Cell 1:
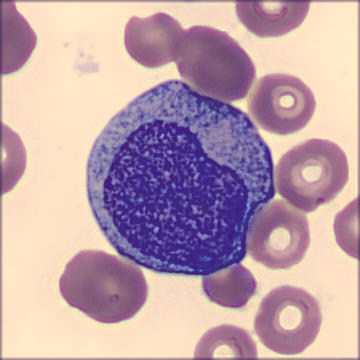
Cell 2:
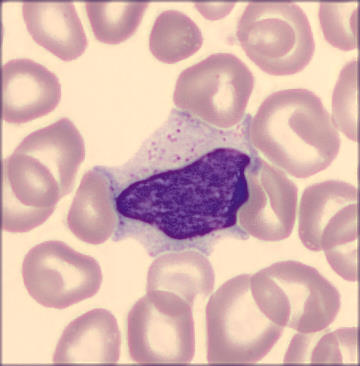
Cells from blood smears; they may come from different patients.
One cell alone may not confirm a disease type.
Cell 1: acute promyelocytic leukemia (AML-M3) cell
Cell 2: large granular lymphocyte